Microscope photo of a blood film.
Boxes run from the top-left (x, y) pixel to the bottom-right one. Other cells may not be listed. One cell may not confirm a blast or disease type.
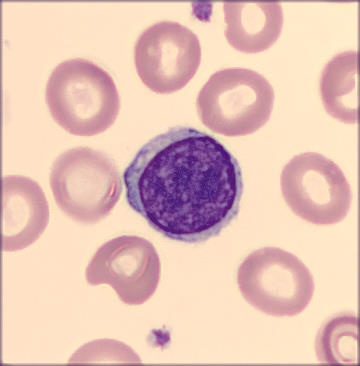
(122, 124) to (243, 244): chronic lymphocytic leukemia cell